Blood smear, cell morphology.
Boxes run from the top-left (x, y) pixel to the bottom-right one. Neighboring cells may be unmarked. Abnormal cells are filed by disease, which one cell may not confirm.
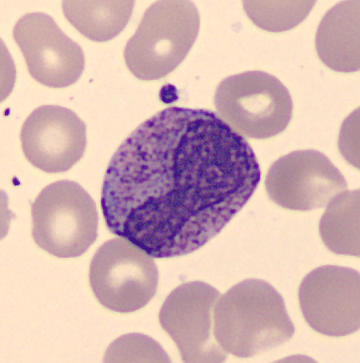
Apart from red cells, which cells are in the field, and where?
Metamyelocyte: (98, 105) to (261, 259)